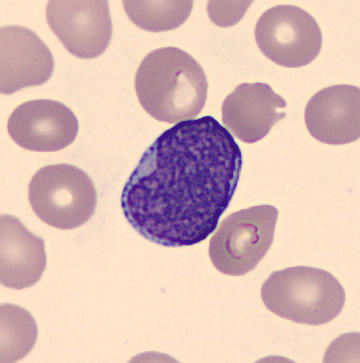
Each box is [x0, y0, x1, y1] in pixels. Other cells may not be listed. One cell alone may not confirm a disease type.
Peripheral blood smear.
Lymphoblast: [118, 116, 244, 248]